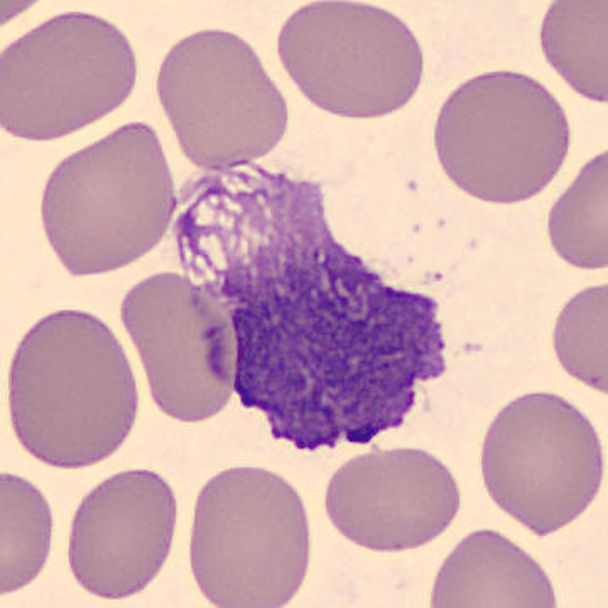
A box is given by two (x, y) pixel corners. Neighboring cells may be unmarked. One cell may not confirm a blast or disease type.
Microscope photo of a blood film.
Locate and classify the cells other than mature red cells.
Lysed cell: (182, 164)-(442, 454)